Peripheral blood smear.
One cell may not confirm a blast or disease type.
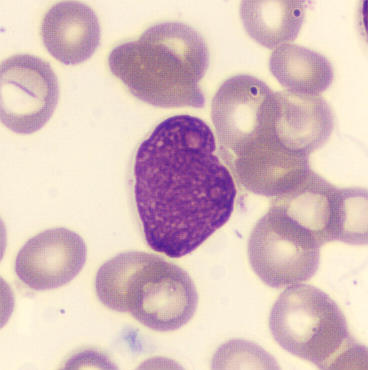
Lymphoblast.